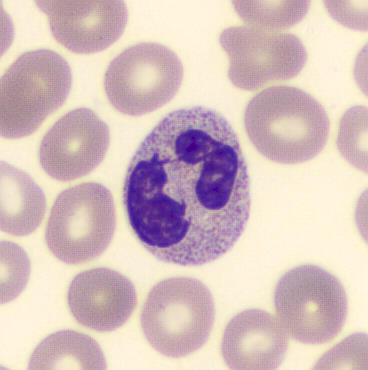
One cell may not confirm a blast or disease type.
Microscope photo of a blood film.
Classified as a neutrophil.